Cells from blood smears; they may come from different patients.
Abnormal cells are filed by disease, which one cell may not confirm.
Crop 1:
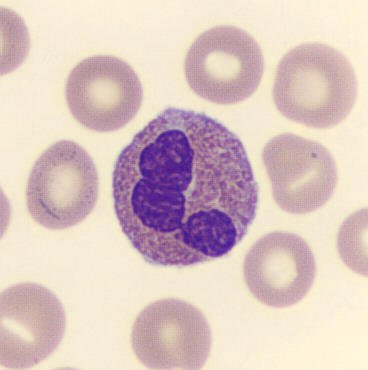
Eosinophil.
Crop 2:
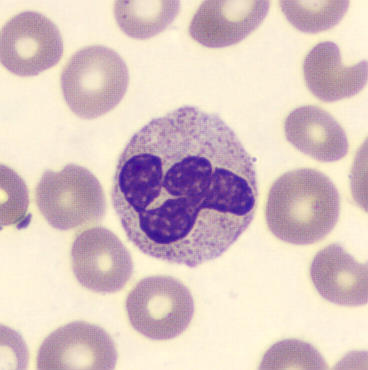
Neutrophil.
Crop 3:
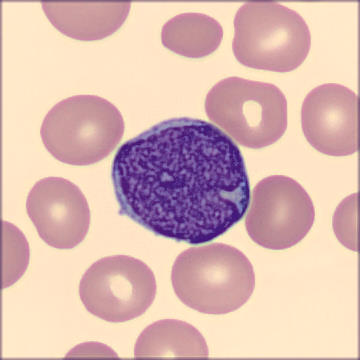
Undifferentiated blast.
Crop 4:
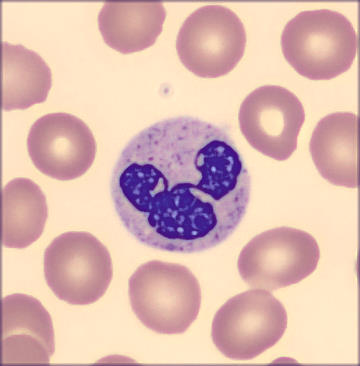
Neutrophil.